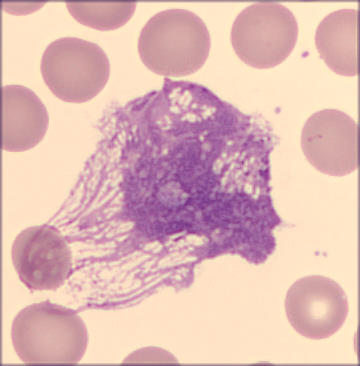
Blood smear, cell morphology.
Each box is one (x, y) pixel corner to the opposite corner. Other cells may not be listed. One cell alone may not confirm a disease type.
Lysed cell: (45, 77) to (280, 308)